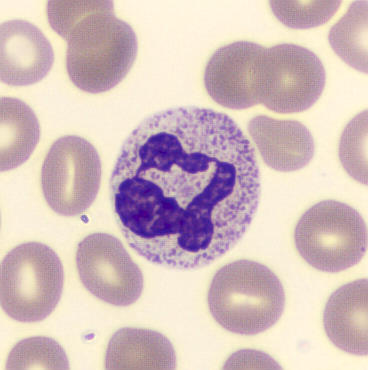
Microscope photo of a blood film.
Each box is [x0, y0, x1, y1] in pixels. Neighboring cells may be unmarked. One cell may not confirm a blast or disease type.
[107, 104, 262, 271]: neutrophil